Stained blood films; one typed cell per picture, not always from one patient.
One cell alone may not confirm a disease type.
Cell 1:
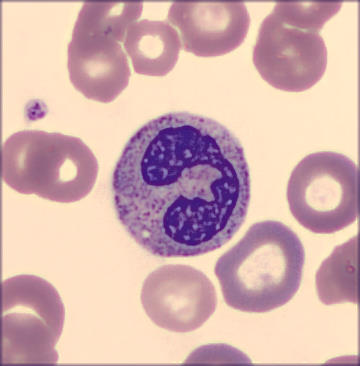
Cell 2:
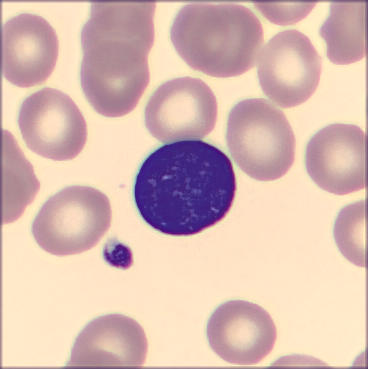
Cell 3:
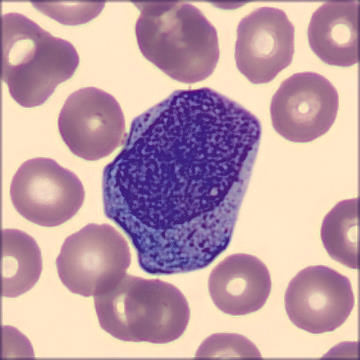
Cell 1: neutrophil
Cell 2: lymphoblast
Cell 3: acute promyelocytic leukemia (AML-M3) cell